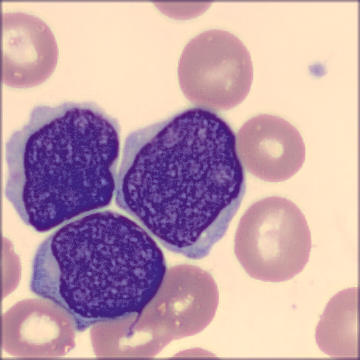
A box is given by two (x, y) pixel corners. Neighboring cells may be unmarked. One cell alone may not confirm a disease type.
Peripheral blood smear.
Undifferentiated blast: (4, 99)-(121, 233)
Undifferentiated blast: (29, 209)-(166, 330)
Undifferentiated blast: (118, 105)-(249, 258)
3 cells are marked: undifferentiated blast (3).